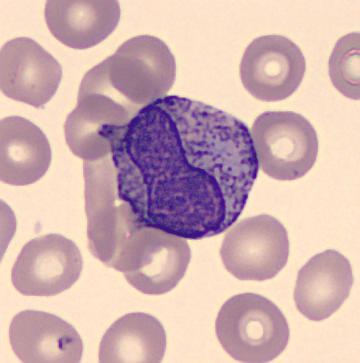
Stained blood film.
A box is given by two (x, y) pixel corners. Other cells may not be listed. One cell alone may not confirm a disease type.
Metamyelocyte: (109, 94)-(261, 243)